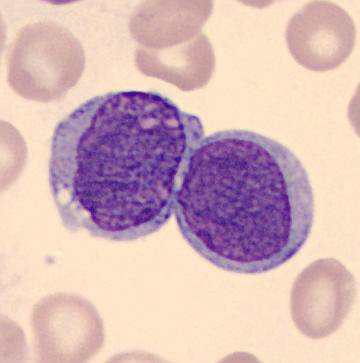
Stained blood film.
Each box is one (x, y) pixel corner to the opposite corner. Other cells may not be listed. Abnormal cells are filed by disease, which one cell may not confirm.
Monoblast: (46, 86) to (200, 245)
Monoblast: (172, 128) to (315, 276)